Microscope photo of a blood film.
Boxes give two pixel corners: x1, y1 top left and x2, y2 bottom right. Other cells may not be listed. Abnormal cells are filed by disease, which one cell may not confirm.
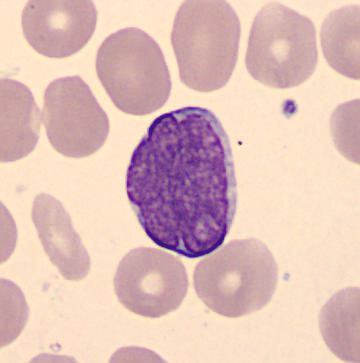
x1=123 y1=105 x2=240 y2=258: mantle cell lymphoma cell